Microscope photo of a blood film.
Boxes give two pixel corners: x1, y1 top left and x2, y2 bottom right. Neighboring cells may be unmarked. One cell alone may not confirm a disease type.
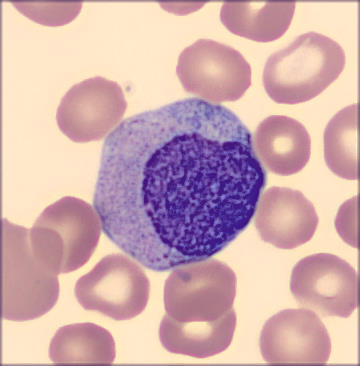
Myelocyte: x1=92 y1=97 x2=267 y2=274